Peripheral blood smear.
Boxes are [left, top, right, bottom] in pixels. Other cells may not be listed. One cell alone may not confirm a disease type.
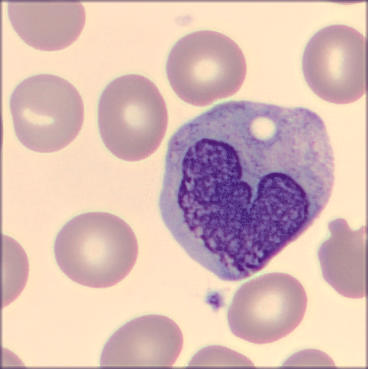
Monocyte: [158, 97, 334, 283]